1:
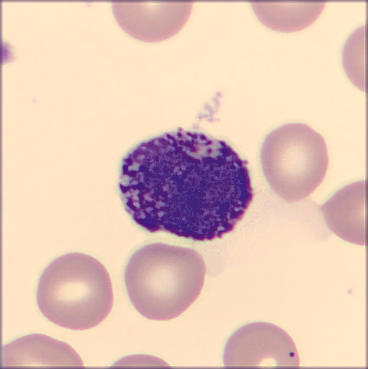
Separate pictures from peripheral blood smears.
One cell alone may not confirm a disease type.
Basophil.
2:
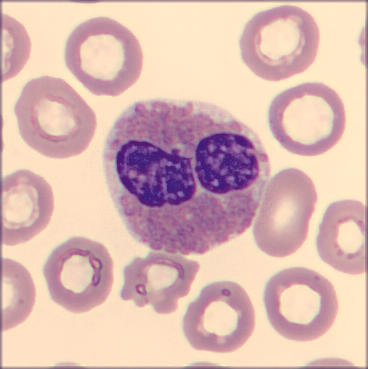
Eosinophil.
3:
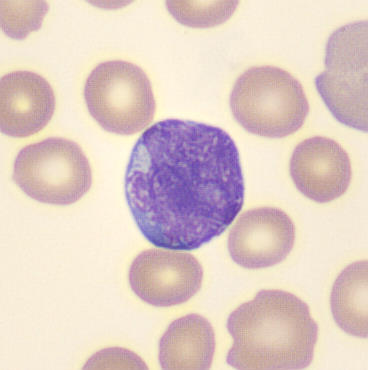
Undifferentiated blast.
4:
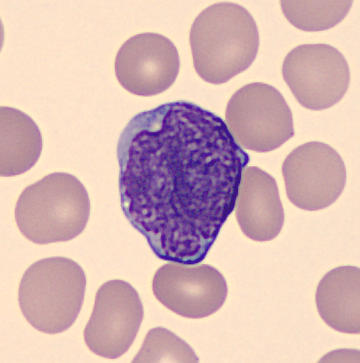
Lymphoblast.